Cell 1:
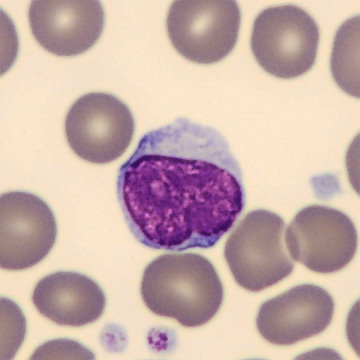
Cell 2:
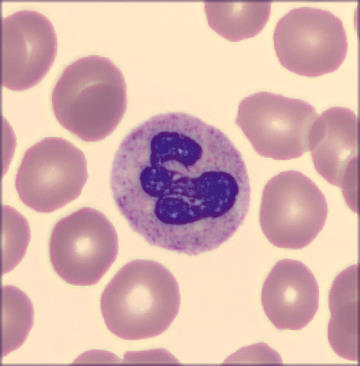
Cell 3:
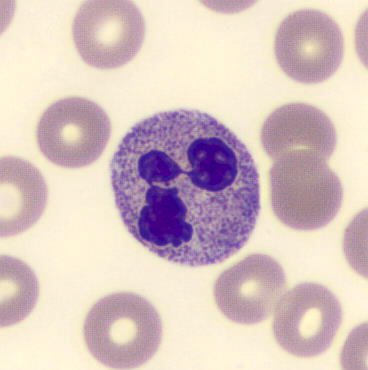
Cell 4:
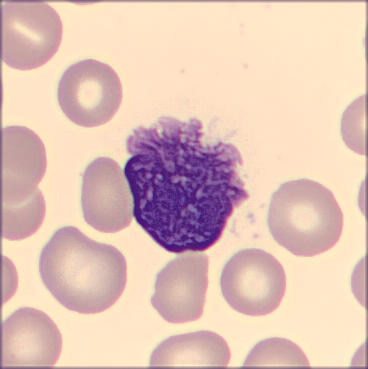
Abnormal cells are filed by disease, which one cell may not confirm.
Cells from blood smears; they may come from different patients.
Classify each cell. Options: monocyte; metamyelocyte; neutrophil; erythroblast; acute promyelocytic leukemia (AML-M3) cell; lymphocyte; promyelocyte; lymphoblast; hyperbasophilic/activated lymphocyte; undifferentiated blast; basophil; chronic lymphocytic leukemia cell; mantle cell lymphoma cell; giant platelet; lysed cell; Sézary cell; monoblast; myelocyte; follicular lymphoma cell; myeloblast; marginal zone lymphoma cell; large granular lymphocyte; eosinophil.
Cell 1: follicular lymphoma cell
Cell 2: neutrophil
Cell 3: neutrophil
Cell 4: lysed cell